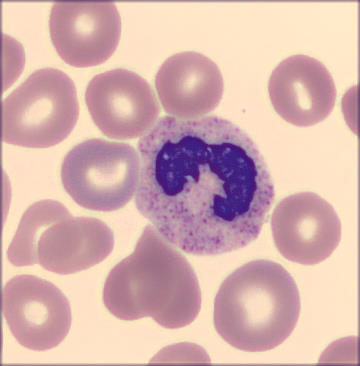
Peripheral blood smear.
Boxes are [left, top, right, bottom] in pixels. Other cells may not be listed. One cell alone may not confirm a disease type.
Neutrophil: [134, 113, 274, 257]